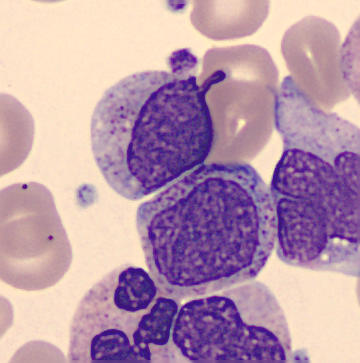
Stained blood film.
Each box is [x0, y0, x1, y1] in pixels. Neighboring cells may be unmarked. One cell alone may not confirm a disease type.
Myelocyte: [88, 66, 215, 201]
Myelocyte: [133, 159, 277, 299]